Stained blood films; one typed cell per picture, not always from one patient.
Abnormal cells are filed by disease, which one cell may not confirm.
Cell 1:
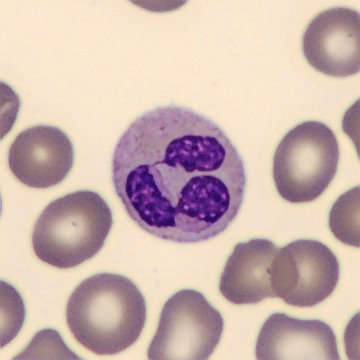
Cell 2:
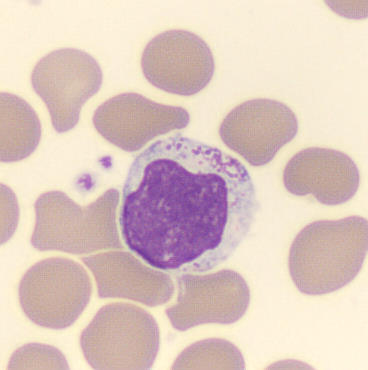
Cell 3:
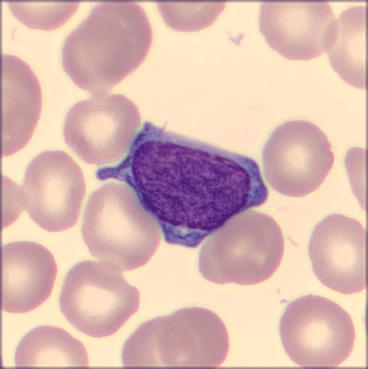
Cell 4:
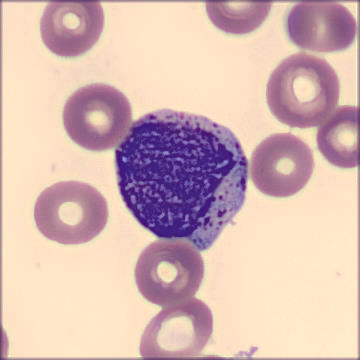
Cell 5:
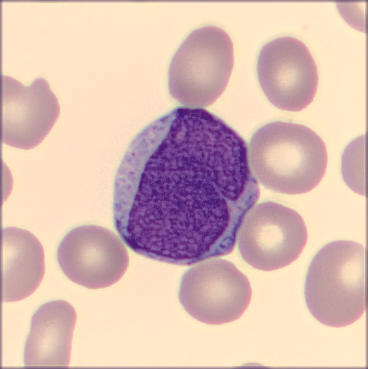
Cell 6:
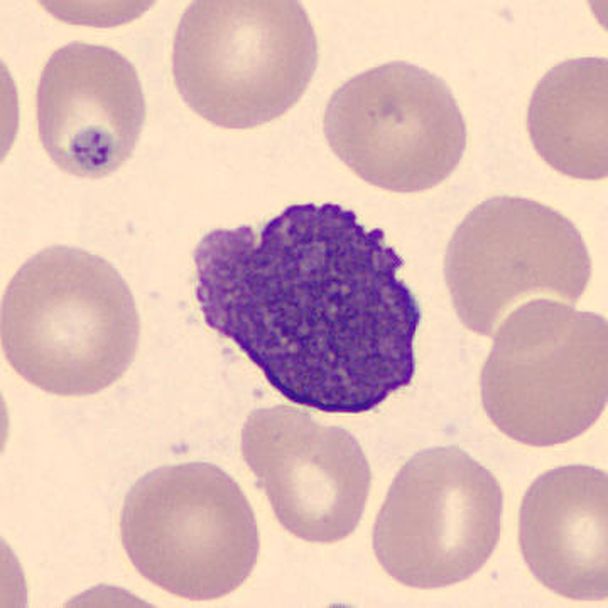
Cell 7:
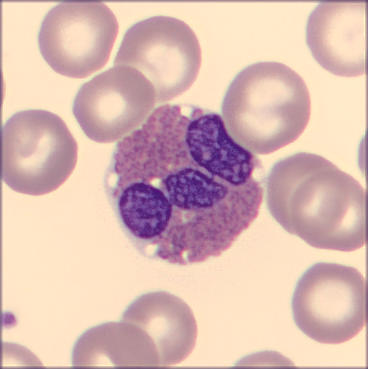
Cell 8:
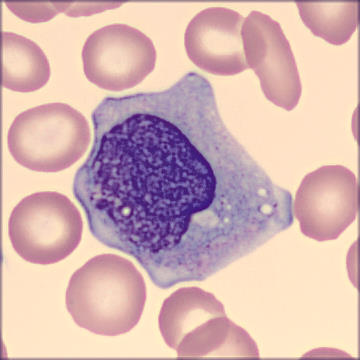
Cell 1: neutrophil
Cell 2: large granular lymphocyte
Cell 3: lymphocyte
Cell 4: acute promyelocytic leukemia (AML-M3) cell
Cell 5: acute promyelocytic leukemia (AML-M3) cell
Cell 6: lysed cell
Cell 7: eosinophil
Cell 8: monocyte